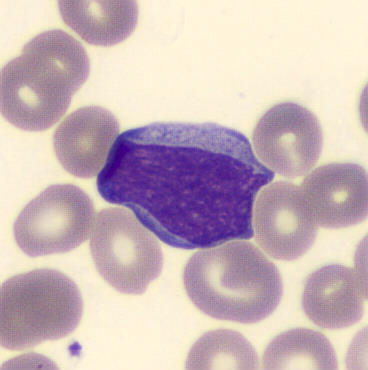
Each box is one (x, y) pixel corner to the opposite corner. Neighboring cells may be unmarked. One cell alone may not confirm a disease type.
Blood smear, cell morphology.
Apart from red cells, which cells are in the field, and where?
Hyperbasophilic/activated lymphocyte: (97, 116) to (274, 250)